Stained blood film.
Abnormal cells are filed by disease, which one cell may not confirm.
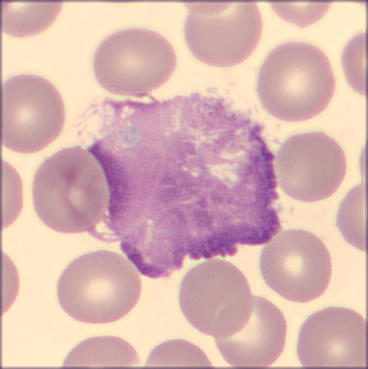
Cell type: lysed cell.